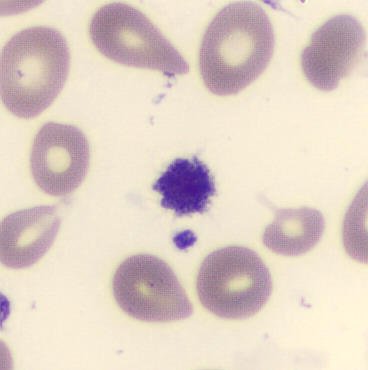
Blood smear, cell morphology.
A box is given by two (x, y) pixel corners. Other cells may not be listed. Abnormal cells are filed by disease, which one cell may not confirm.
(149, 155)-(219, 219): giant platelet